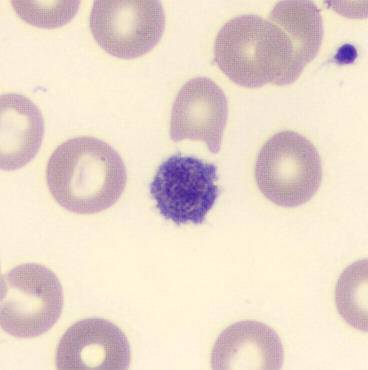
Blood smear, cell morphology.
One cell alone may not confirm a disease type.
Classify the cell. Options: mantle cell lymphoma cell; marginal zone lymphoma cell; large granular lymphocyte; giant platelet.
This is a giant platelet.